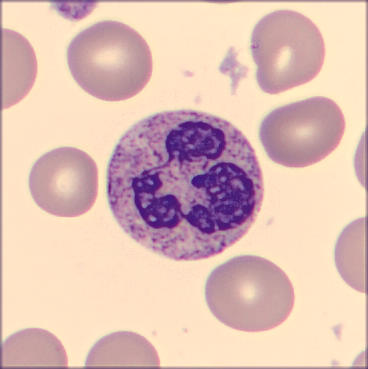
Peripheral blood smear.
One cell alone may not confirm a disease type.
Neutrophil.